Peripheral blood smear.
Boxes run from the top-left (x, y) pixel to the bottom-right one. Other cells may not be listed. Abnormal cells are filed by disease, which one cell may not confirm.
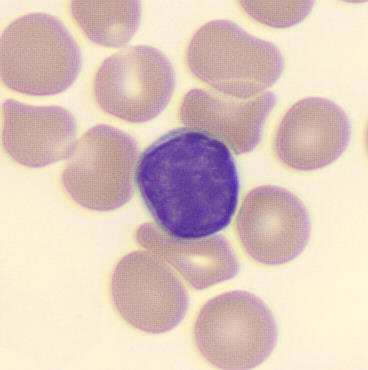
(134, 125) to (242, 240): chronic lymphocytic leukemia cell